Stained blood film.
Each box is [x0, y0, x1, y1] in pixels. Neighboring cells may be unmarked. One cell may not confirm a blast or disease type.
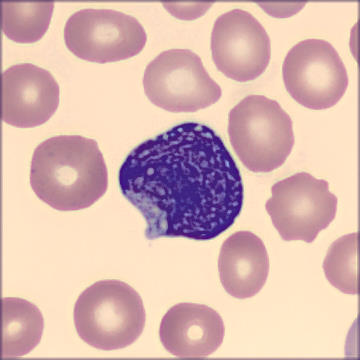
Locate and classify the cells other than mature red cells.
Lymphoblast: [118, 119, 247, 244]